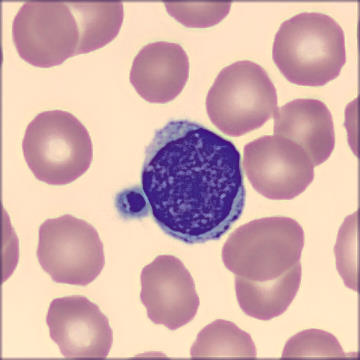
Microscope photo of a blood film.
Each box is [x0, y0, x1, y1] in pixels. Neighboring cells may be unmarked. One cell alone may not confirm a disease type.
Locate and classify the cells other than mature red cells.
Chronic lymphocytic leukemia cell: [141, 117, 243, 245]